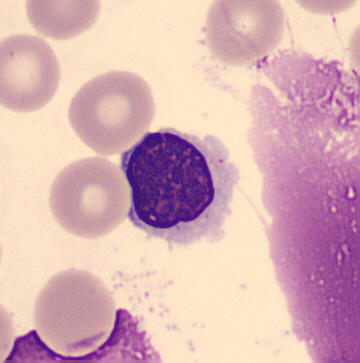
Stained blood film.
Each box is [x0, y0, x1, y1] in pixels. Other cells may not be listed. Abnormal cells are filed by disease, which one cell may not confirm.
[119, 127, 237, 246]: large granular lymphocyte